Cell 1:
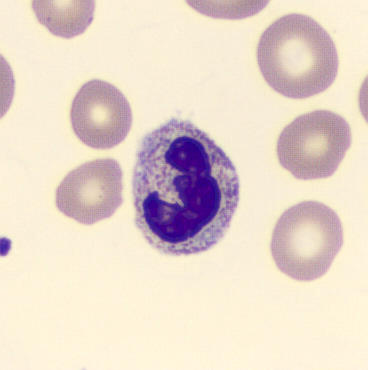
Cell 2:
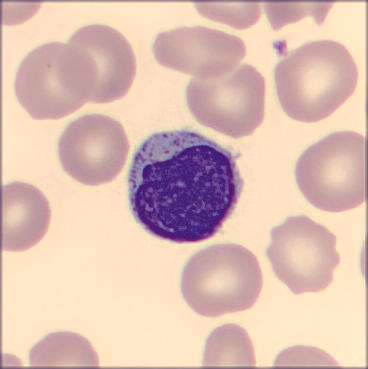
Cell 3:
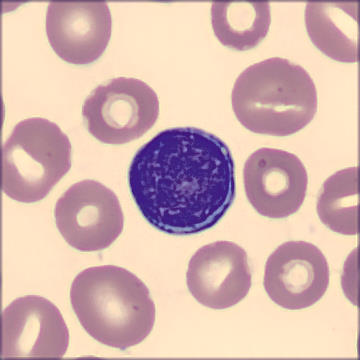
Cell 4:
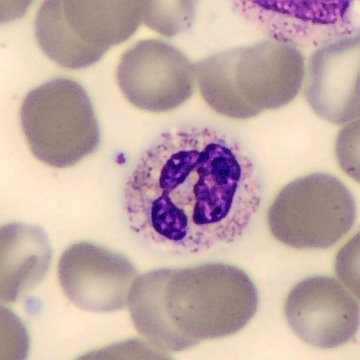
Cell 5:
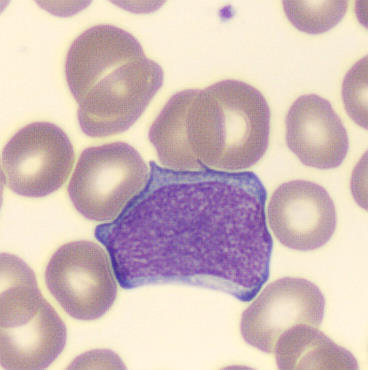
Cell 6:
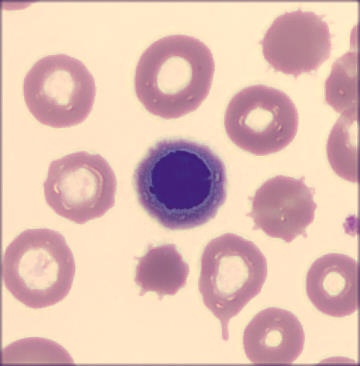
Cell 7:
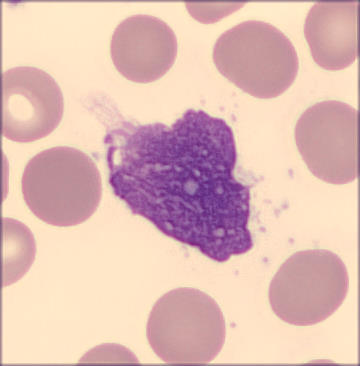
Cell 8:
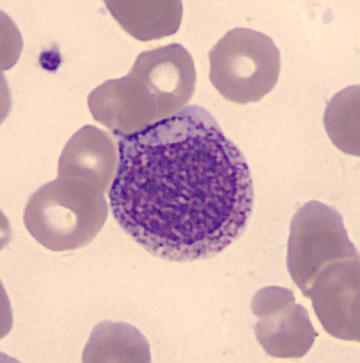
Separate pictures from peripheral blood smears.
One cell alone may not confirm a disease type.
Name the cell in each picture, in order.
Cell 1: neutrophil
Cell 2: large granular lymphocyte
Cell 3: mantle cell lymphoma cell
Cell 4: neutrophil
Cell 5: undifferentiated blast
Cell 6: erythroblast
Cell 7: lysed cell
Cell 8: myelocyte